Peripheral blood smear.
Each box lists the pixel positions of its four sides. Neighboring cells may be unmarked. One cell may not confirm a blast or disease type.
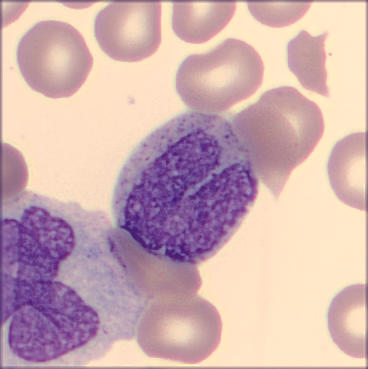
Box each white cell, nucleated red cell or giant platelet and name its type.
Monocyte: left=2, top=189, right=148, bottom=366
Monocyte: left=110, top=111, right=258, bottom=265